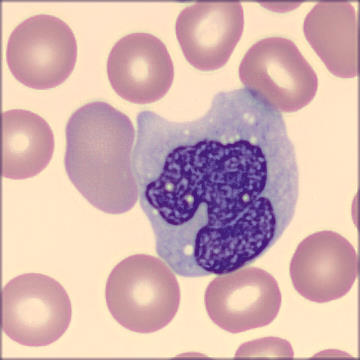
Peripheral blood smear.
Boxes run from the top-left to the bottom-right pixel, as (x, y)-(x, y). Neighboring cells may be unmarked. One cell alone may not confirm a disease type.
Monocyte: (138, 87)-(299, 280)